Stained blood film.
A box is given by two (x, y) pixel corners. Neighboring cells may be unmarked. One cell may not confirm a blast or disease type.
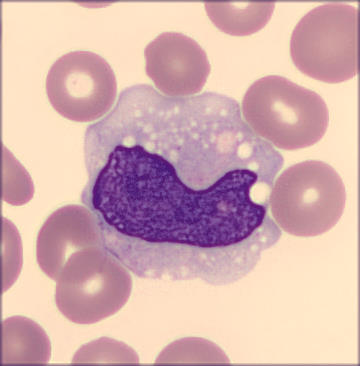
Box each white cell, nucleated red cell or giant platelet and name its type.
Monocyte: (82, 82)-(282, 288)